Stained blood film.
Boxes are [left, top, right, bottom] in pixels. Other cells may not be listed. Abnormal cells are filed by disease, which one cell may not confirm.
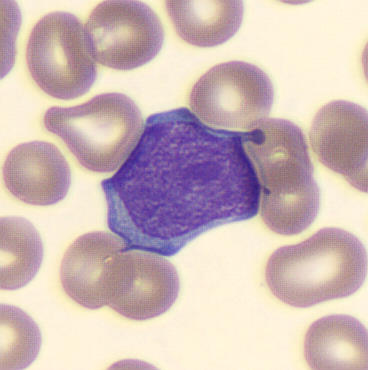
[100, 104, 262, 258]: undifferentiated blast